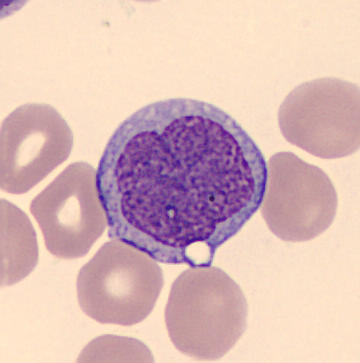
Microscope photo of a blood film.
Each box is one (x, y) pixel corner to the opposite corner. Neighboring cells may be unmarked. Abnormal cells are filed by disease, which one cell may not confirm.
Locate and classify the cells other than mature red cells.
Monoblast: (0, 0) to (43, 23)
Monoblast: (93, 96) to (269, 267)